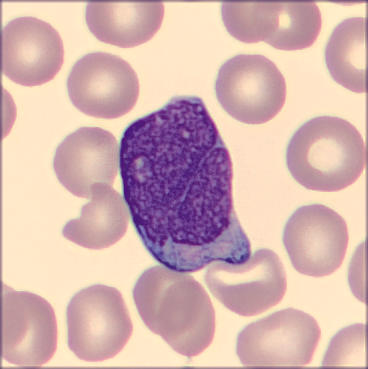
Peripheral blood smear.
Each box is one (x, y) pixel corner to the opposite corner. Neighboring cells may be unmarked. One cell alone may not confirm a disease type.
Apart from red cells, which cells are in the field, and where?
Lymphoblast: (117, 93) to (243, 275)